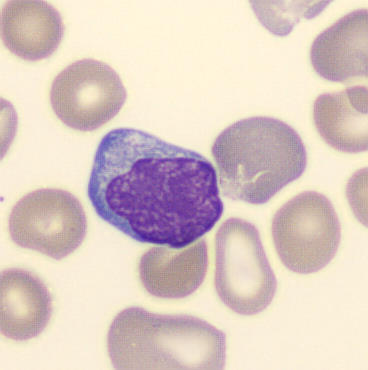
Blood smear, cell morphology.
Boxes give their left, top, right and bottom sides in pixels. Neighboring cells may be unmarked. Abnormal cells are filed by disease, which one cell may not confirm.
left=83, top=123, right=226, bottom=252: hyperbasophilic/activated lymphocyte